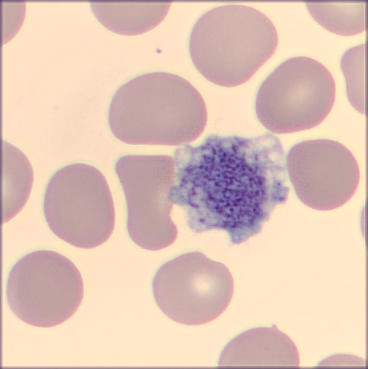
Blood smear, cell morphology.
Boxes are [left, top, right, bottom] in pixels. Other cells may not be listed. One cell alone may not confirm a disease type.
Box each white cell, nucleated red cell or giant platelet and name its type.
Giant platelet: [170, 131, 286, 245]